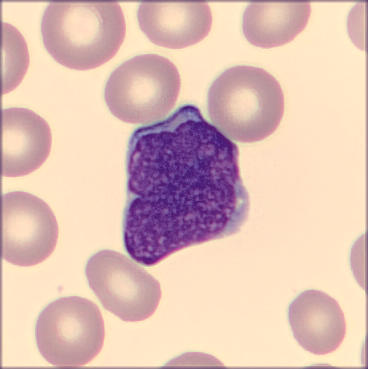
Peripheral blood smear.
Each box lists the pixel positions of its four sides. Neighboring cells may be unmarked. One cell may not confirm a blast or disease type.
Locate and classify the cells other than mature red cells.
Lymphoblast: left=121, top=102, right=249, bottom=265